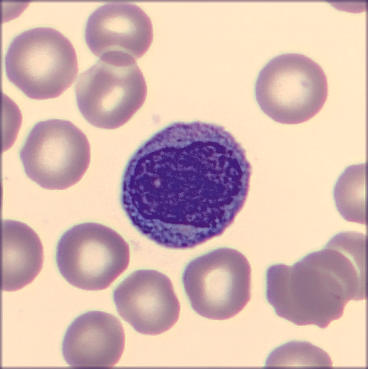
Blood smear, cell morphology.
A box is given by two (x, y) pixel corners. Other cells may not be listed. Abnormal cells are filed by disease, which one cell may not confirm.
(117, 119)-(254, 251): monocyte